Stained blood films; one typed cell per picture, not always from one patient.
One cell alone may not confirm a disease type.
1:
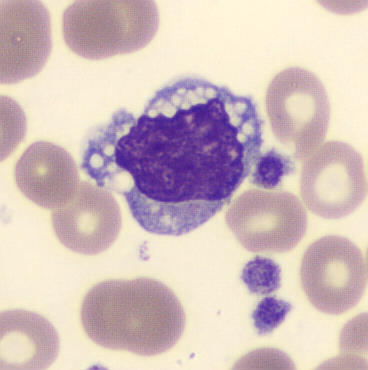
Monocyte.
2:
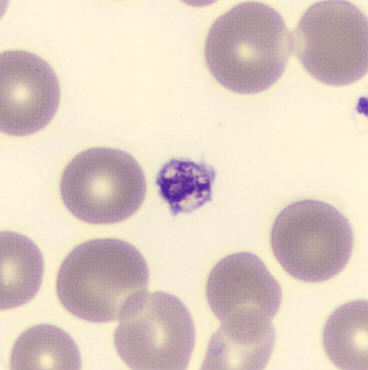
Giant platelet.